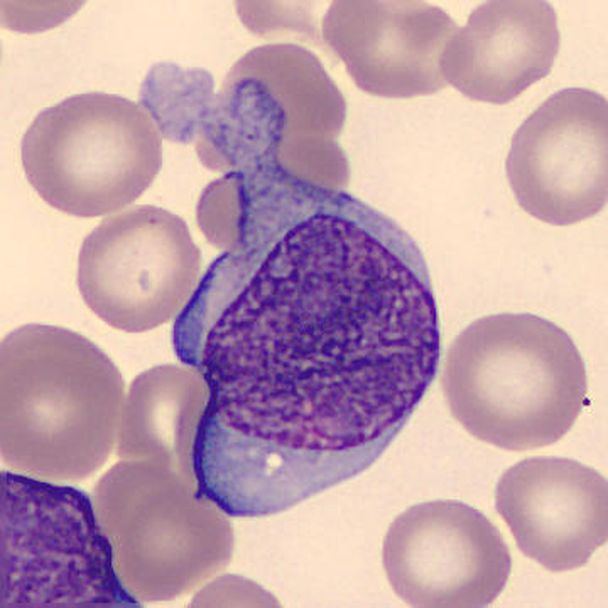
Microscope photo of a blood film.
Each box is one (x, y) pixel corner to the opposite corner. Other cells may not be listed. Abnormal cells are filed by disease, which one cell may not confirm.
Myeloblast: (170, 152) to (444, 520)